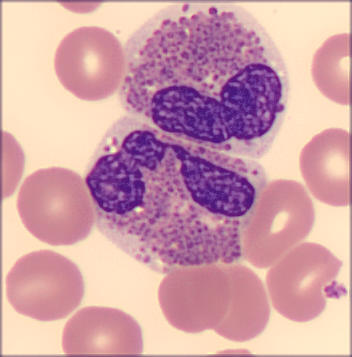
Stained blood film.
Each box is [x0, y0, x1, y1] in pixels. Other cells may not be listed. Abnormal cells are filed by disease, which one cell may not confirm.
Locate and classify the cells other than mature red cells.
Eosinophil: [83, 116, 264, 275]
Eosinophil: [119, 0, 291, 162]